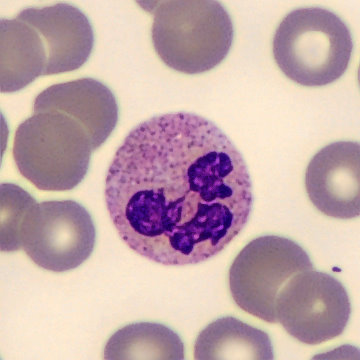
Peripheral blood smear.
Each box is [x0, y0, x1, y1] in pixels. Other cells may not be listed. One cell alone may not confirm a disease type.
[101, 110, 256, 269]: neutrophil